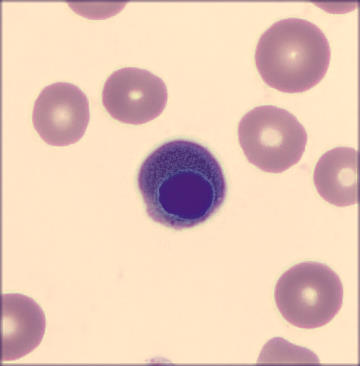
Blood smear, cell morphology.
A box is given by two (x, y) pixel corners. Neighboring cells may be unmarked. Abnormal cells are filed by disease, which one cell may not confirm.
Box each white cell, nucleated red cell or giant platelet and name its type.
Erythroblast: (137, 136)-(227, 230)